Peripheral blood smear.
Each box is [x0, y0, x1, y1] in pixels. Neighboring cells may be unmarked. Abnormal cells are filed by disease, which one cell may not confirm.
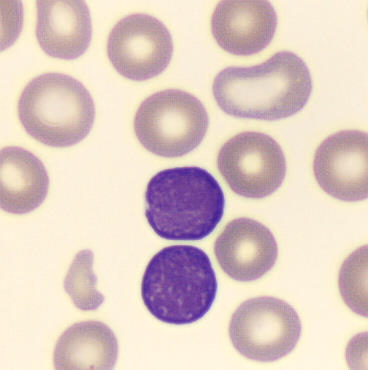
[137, 243, 218, 325]: follicular lymphoma cell
[141, 162, 226, 242]: follicular lymphoma cell